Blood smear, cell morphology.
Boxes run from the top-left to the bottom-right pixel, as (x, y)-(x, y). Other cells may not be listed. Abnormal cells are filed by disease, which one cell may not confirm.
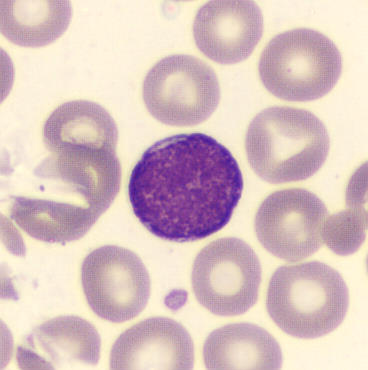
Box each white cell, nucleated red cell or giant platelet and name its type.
Mantle cell lymphoma cell: (126, 128)-(244, 244)